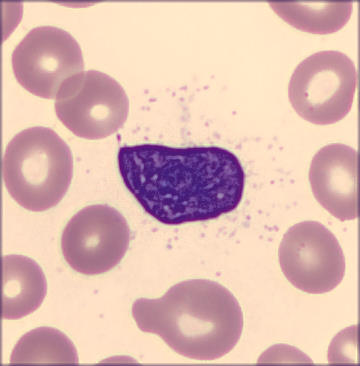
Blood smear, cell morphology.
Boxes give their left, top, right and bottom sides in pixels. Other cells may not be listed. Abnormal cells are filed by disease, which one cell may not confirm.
Lysed cell: left=117, top=140, right=247, bottom=227